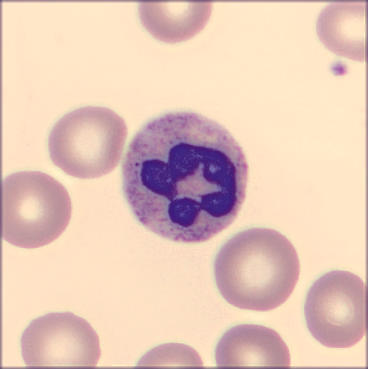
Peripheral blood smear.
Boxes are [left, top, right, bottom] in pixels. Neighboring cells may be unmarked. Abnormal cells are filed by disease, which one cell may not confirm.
Neutrophil: [120, 108, 249, 244]